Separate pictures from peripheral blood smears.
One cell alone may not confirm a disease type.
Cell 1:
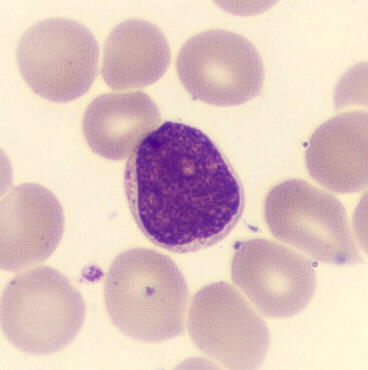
Myeloblast.
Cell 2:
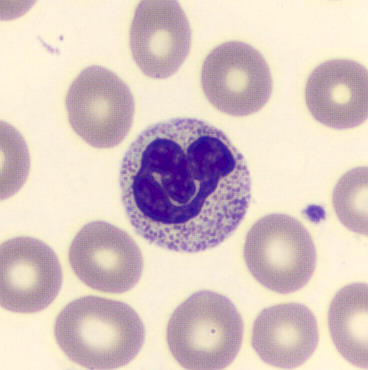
Neutrophil.
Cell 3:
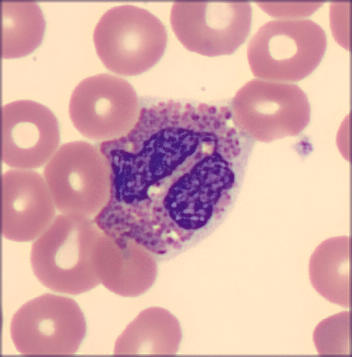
Eosinophil.
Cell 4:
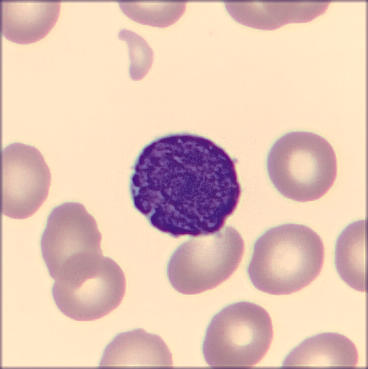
Lymphoblast.